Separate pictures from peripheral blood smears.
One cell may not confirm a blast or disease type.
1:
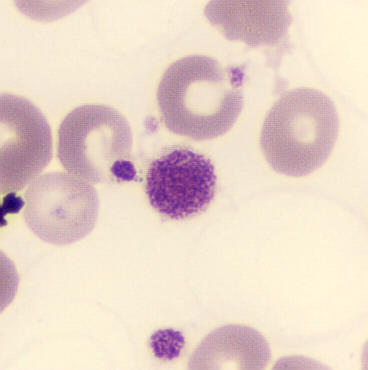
Giant platelet.
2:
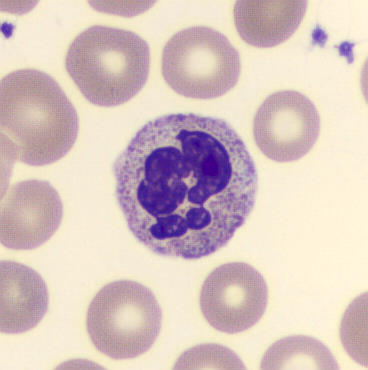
Neutrophil.
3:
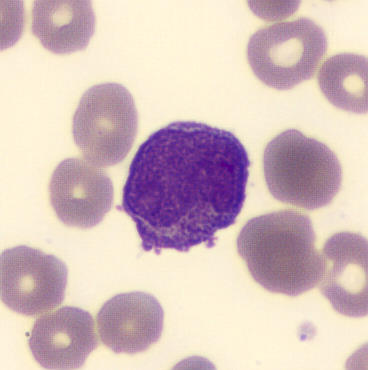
Acute promyelocytic leukemia (AML-M3) cell.
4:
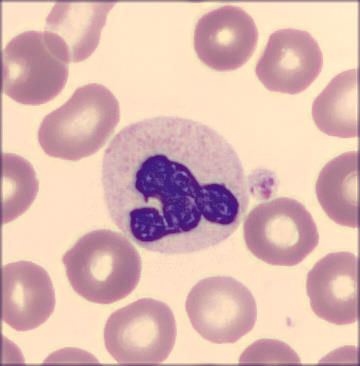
Neutrophil.